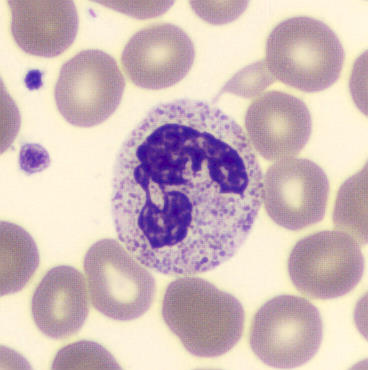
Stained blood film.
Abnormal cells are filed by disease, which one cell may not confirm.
Neutrophil.